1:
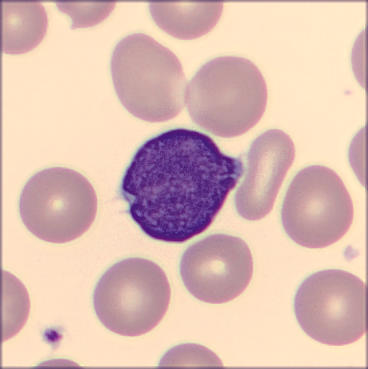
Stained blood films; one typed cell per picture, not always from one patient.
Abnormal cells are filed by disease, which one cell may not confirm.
Follicular lymphoma cell.
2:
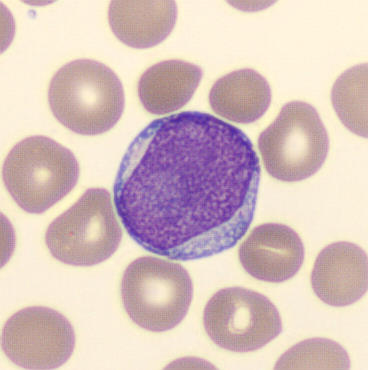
Monoblast.
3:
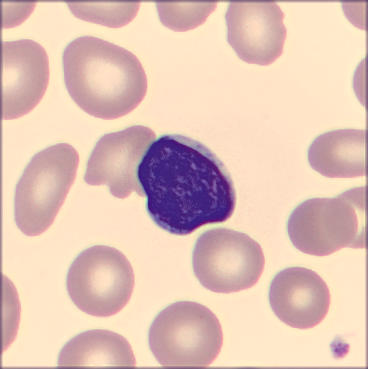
Chronic lymphocytic leukemia cell.
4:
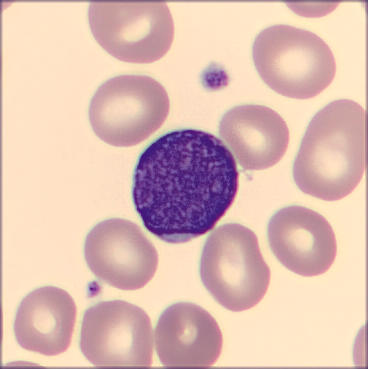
Lymphoblast.